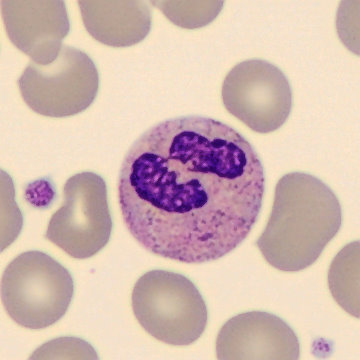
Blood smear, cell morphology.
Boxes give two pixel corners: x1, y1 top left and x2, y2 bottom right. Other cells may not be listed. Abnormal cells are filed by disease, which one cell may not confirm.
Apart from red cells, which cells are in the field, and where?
Neutrophil: x1=114 y1=113 x2=269 y2=265